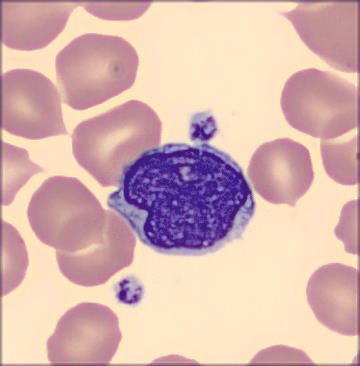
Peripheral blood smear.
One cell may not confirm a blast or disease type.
The cell is a follicular lymphoma cell.